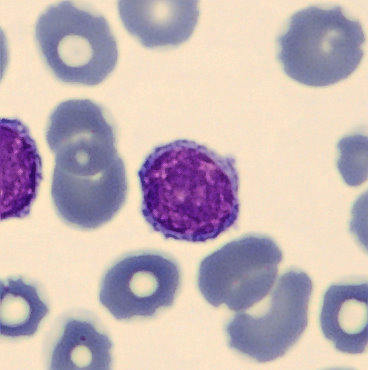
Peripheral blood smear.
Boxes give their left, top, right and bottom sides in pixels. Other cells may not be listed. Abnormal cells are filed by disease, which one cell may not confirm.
left=0, top=116, right=46, bottom=223: chronic lymphocytic leukemia cell
left=135, top=136, right=243, bottom=244: chronic lymphocytic leukemia cell